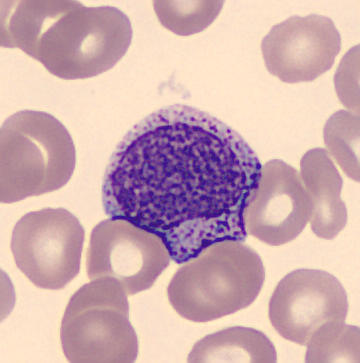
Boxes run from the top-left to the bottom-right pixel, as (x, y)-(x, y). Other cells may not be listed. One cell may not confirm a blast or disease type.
Microscope photo of a blood film.
Myelocyte: (100, 104)-(261, 263)